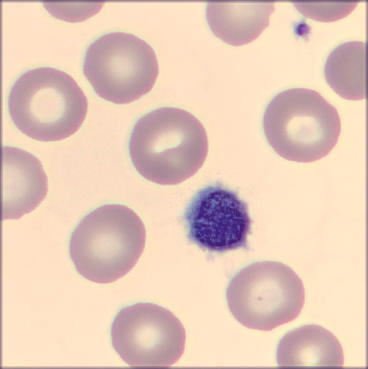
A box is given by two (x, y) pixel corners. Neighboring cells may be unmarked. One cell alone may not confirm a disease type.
Peripheral blood smear.
Giant platelet: (179, 185)-(254, 252)